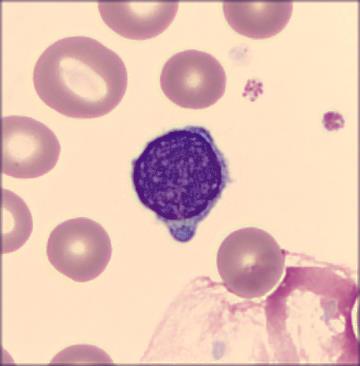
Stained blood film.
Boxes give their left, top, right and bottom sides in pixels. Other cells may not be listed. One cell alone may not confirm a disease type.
Chronic lymphocytic leukemia cell: left=130, top=124, right=229, bottom=244